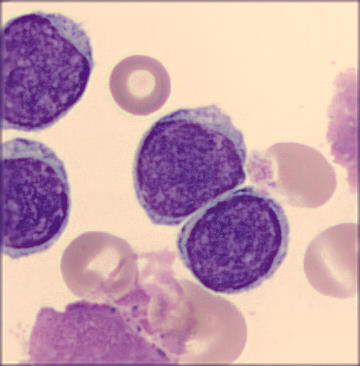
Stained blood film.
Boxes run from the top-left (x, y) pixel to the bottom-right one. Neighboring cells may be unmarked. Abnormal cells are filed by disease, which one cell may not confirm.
4 cells are marked: chronic lymphocytic leukemia cell (4).
Chronic lymphocytic leukemia cell: (0, 9) to (94, 131)
Chronic lymphocytic leukemia cell: (0, 136) to (71, 258)
Chronic lymphocytic leukemia cell: (131, 103) to (248, 226)
Chronic lymphocytic leukemia cell: (178, 189) to (292, 294)